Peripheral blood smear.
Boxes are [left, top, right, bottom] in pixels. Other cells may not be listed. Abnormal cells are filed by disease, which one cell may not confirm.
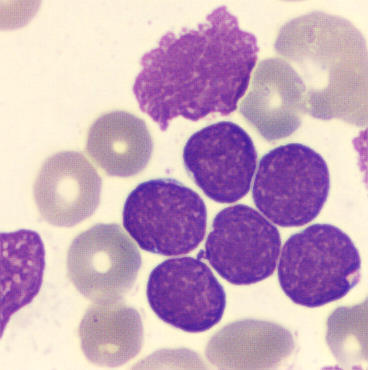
7 cells are marked: follicular lymphoma cell (6) and lysed cell (1).
Follicular lymphoma cell: [120, 176, 208, 256]
Follicular lymphoma cell: [123, 252, 249, 310]
Lysed cell: [137, 12, 265, 104]
Follicular lymphoma cell: [166, 101, 243, 195]
Follicular lymphoma cell: [195, 207, 260, 286]
Follicular lymphoma cell: [254, 129, 331, 231]
Follicular lymphoma cell: [273, 214, 360, 316]